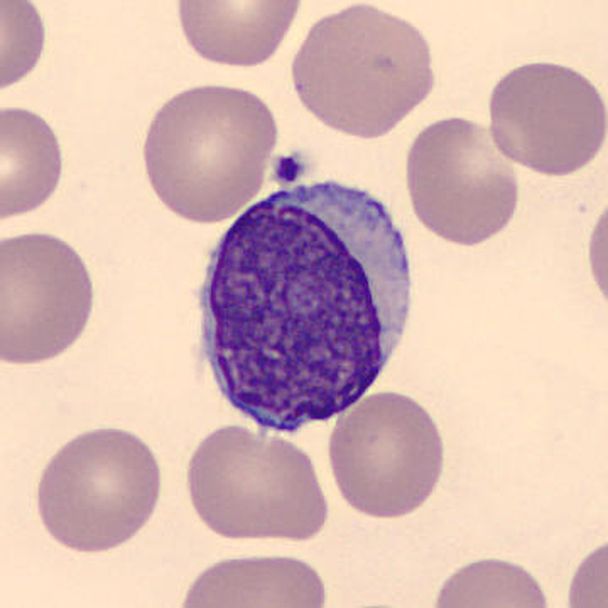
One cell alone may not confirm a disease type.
Peripheral blood smear.
Marginal zone lymphoma cell.